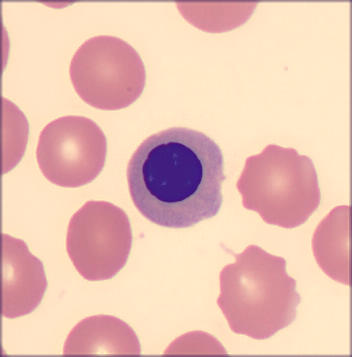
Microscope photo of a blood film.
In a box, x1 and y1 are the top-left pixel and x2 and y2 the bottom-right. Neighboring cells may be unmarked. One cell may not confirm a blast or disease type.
Erythroblast: x1=127 y1=125 x2=225 y2=229